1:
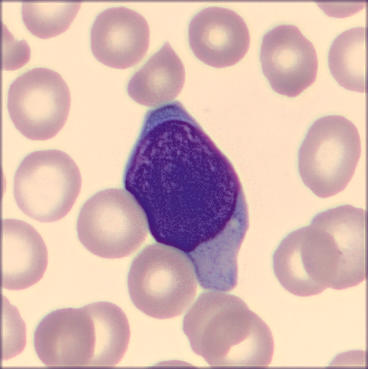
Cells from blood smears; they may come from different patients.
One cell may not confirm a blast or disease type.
Sézary cell.
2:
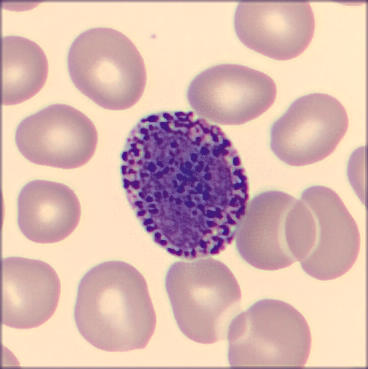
Basophil.
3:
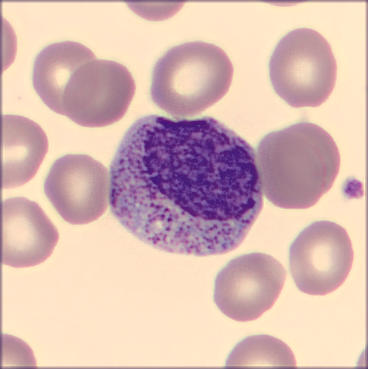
Myelocyte.
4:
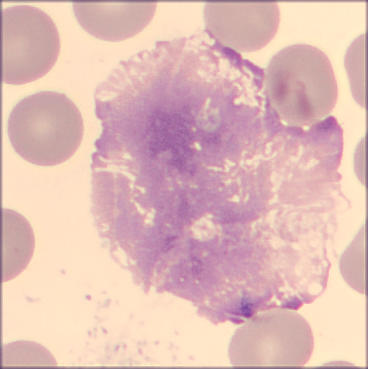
Lysed cell.
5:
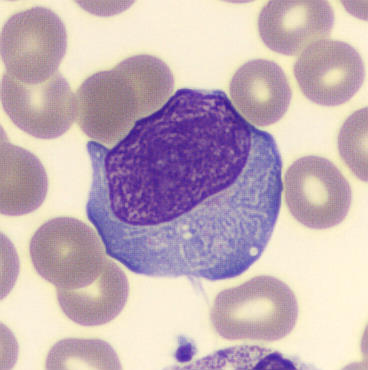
Hyperbasophilic/activated lymphocyte.
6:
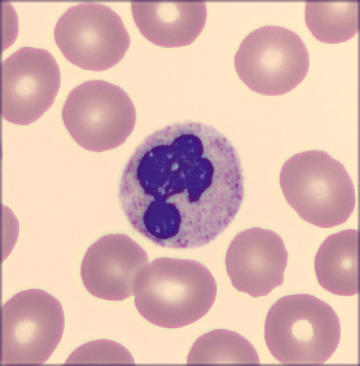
Neutrophil.